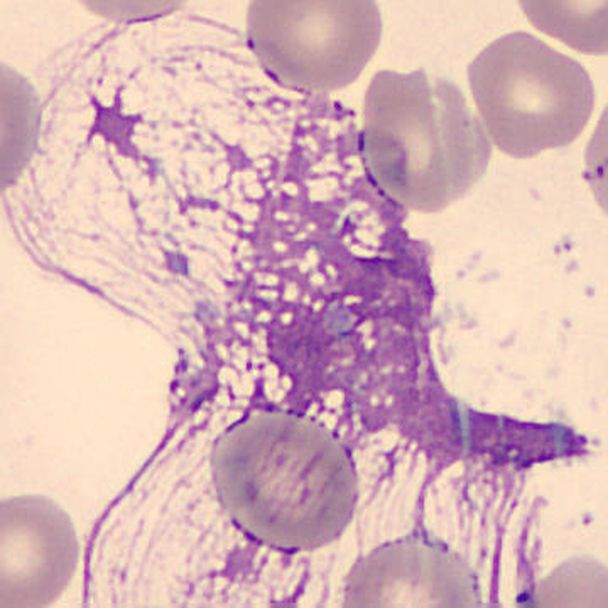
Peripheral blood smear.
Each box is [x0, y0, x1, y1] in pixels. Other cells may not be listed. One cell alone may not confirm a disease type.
[28, 42, 433, 566]: lysed cell